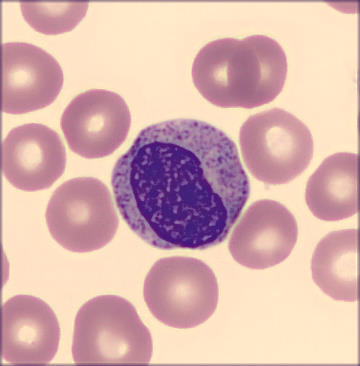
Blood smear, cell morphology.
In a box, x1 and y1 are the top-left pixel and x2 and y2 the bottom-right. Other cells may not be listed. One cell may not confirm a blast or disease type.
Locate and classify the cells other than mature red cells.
Myelocyte: x1=108 y1=117 x2=249 y2=253